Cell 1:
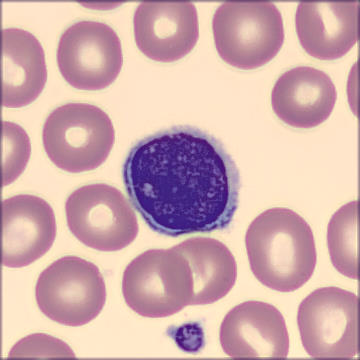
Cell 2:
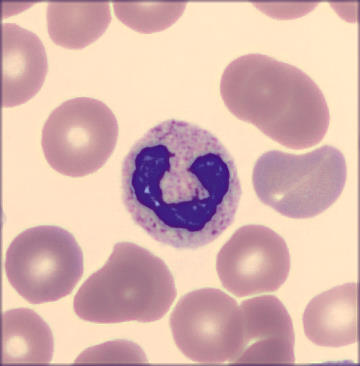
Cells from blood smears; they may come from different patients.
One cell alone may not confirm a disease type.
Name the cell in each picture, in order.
Cell 1: chronic lymphocytic leukemia cell
Cell 2: neutrophil